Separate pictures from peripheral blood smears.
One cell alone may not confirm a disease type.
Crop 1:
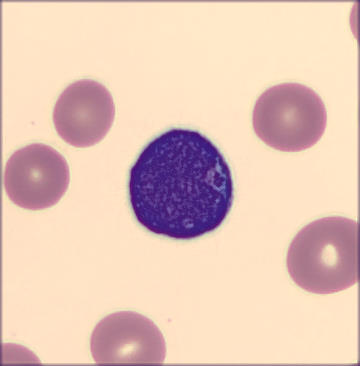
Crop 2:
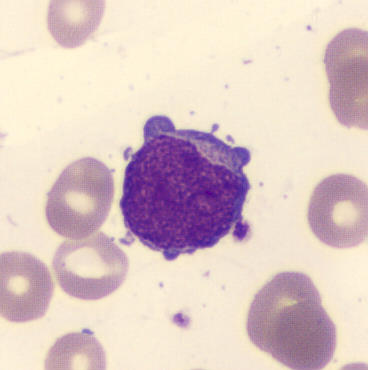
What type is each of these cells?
Crop 1: lymphoblast
Crop 2: myeloblast